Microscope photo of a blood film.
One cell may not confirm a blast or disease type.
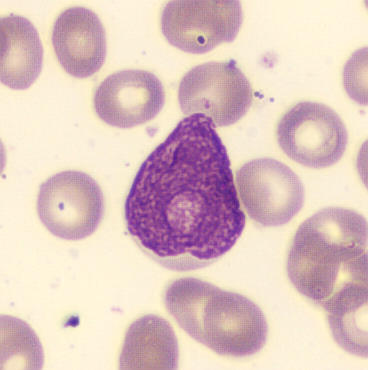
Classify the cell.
Lymphoblast.